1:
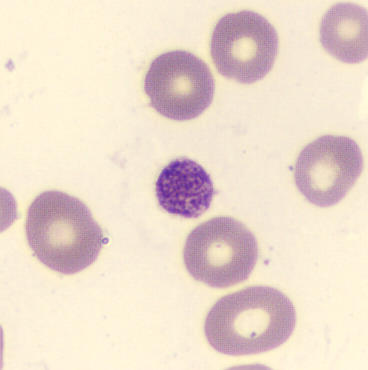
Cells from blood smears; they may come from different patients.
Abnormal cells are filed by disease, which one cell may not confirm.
Giant platelet.
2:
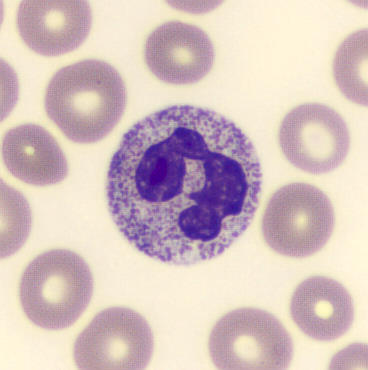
Neutrophil.